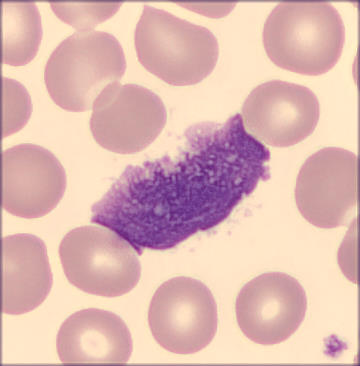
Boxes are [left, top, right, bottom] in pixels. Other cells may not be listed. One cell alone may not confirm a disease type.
Stained blood film.
Lysed cell: [88, 118, 270, 256]